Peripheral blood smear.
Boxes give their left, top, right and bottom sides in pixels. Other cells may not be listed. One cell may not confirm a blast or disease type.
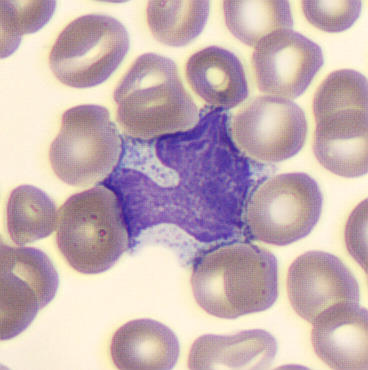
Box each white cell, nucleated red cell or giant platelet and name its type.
Large granular lymphocyte: left=96, top=104, right=263, bottom=272